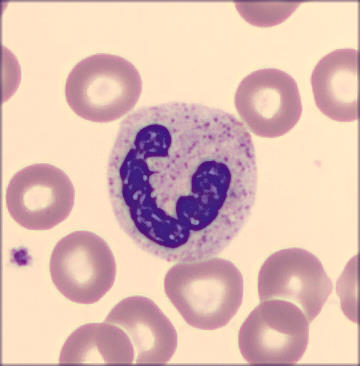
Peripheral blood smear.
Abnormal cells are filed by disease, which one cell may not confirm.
Classified as a neutrophil.